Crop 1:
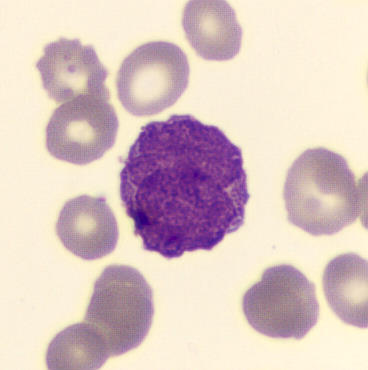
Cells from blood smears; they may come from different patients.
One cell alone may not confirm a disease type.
Acute promyelocytic leukemia (AML-M3) cell.
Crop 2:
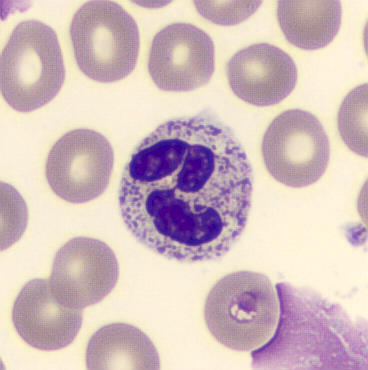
Neutrophil.
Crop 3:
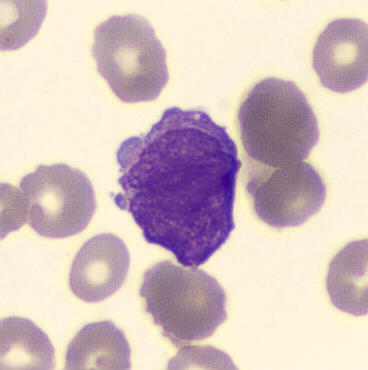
Acute promyelocytic leukemia (AML-M3) cell.
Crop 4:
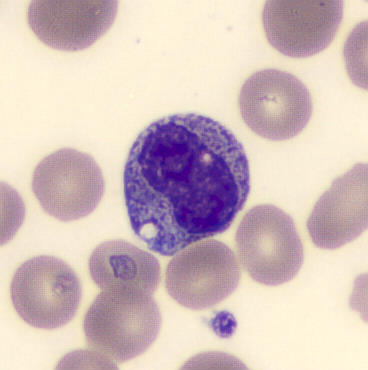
Metamyelocyte.
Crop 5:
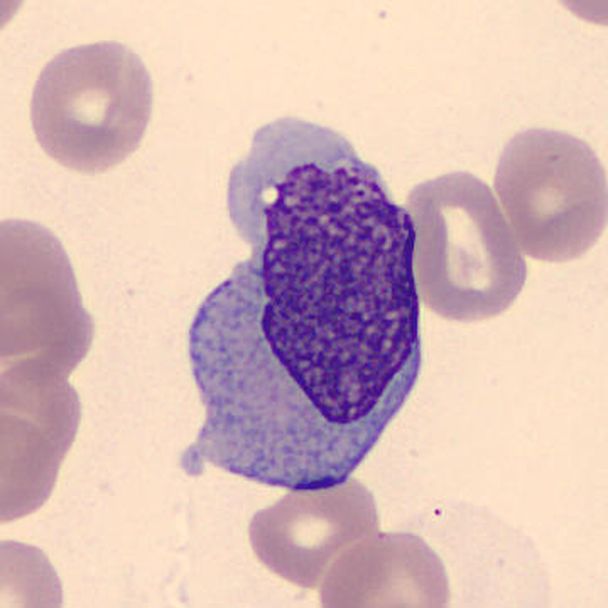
Monoblast.
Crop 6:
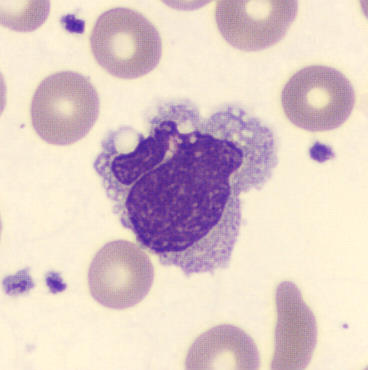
Monocyte.
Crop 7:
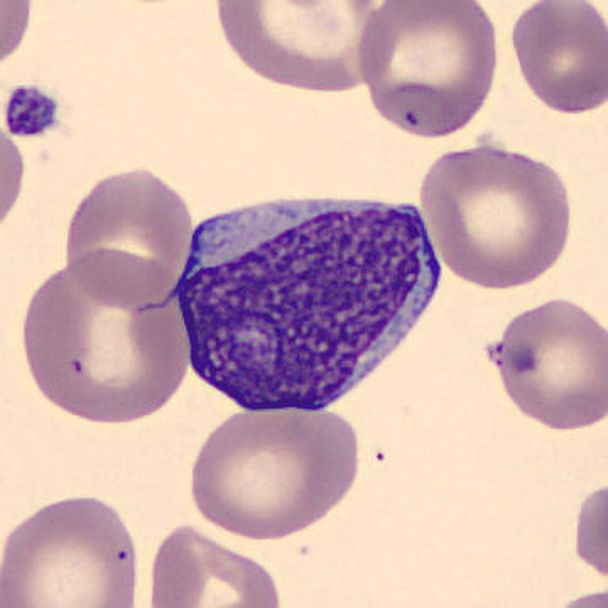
Myeloblast.
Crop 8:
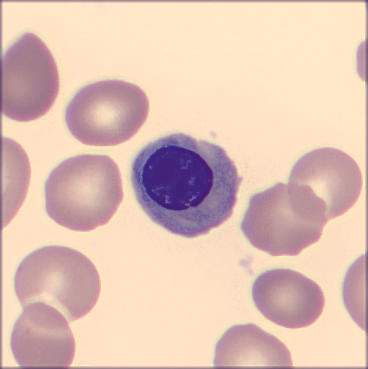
Erythroblast.